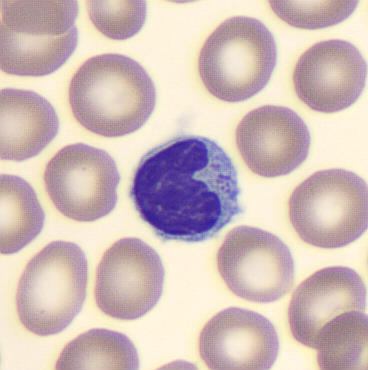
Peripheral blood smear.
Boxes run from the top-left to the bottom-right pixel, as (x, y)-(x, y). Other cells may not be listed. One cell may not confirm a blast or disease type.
(128, 132)-(243, 243): large granular lymphocyte